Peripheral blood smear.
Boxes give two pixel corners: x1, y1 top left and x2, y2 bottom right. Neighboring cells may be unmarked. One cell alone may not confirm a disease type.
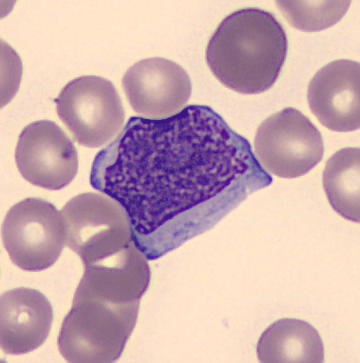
Myeloblast: x1=89 y1=99 x2=267 y2=260